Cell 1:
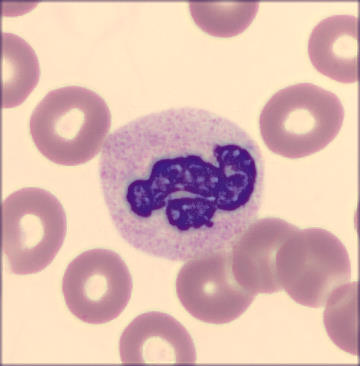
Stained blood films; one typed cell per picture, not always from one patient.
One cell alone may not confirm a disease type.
Neutrophil.
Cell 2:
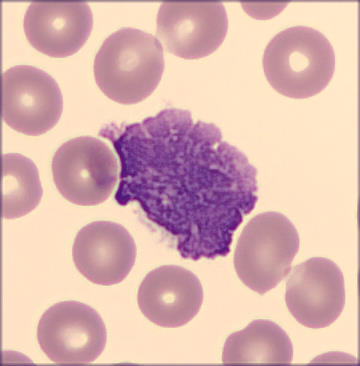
Lysed cell.
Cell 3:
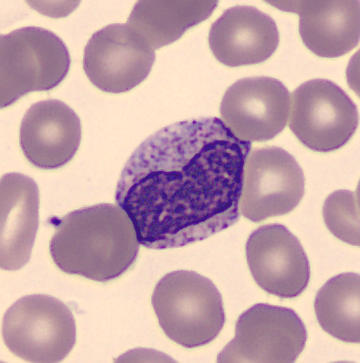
Metamyelocyte.
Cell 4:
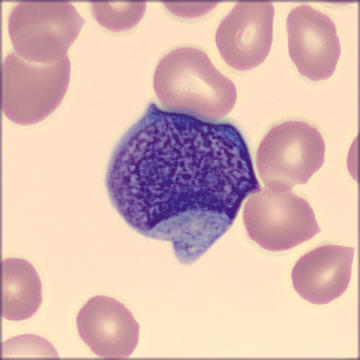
Lymphoblast.
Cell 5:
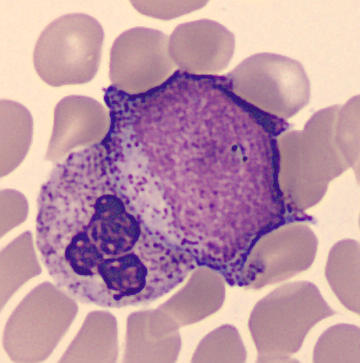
Monocyte.
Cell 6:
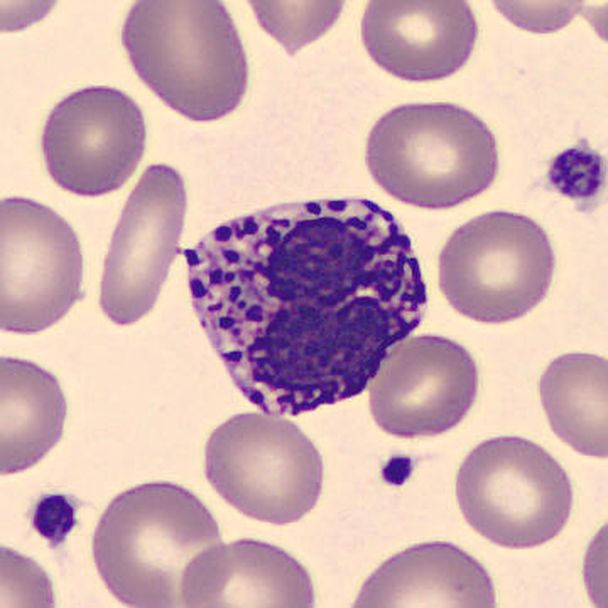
Basophil.